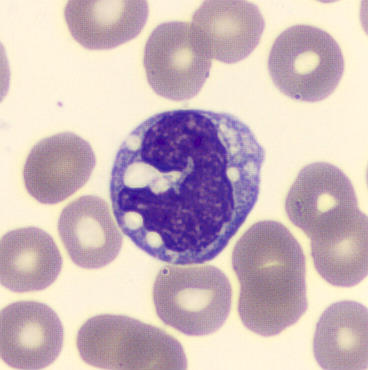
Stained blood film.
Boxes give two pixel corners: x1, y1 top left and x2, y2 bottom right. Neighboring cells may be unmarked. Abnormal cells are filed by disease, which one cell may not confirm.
x1=107 y1=106 x2=265 y2=266: monocyte